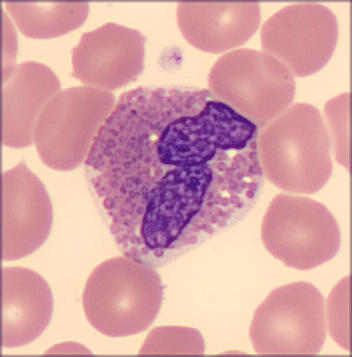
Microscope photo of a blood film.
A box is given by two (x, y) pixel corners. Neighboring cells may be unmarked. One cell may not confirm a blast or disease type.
(83, 82)-(264, 271): eosinophil